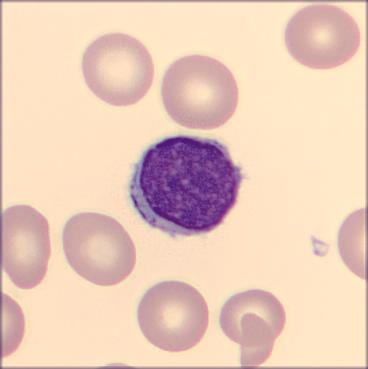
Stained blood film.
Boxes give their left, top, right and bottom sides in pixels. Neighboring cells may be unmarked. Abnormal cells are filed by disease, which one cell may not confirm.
left=127, top=133, right=241, bottom=238: marginal zone lymphoma cell